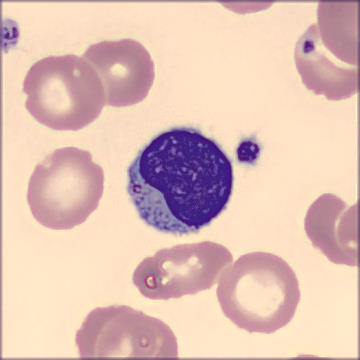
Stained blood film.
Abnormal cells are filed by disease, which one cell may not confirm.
Large granular lymphocyte.